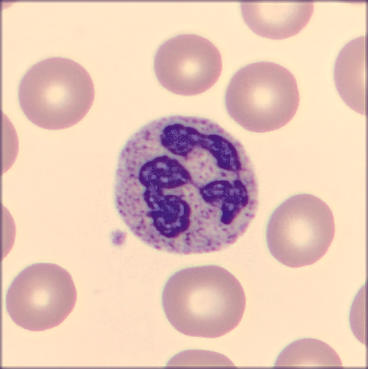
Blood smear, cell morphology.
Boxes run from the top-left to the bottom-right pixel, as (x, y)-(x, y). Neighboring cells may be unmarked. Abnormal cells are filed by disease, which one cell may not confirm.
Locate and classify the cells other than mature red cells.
Neutrophil: (112, 113)-(260, 258)